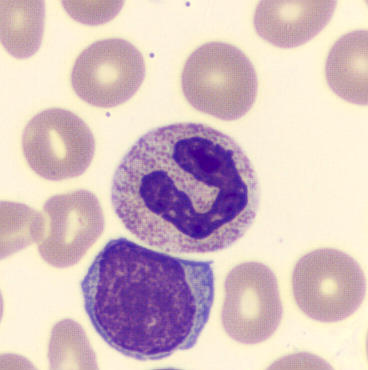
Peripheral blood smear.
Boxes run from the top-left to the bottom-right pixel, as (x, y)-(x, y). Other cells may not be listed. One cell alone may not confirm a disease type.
Neutrophil: (106, 101)-(237, 271)